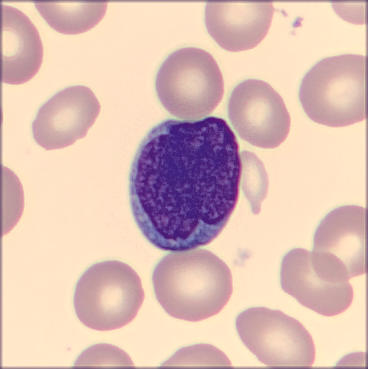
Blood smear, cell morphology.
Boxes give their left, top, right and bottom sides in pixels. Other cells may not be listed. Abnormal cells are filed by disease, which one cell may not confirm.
left=127, top=114, right=242, bottom=250: lymphoblast